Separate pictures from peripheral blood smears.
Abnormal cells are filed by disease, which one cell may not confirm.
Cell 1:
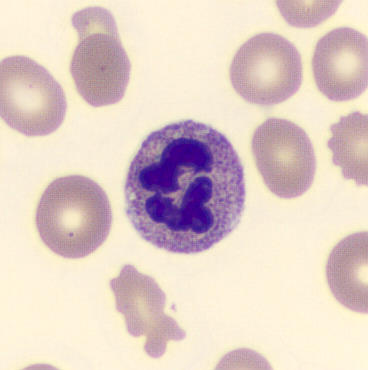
Neutrophil.
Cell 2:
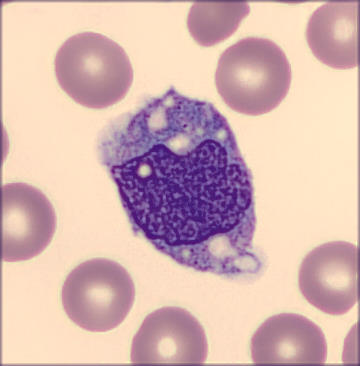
Monocyte.
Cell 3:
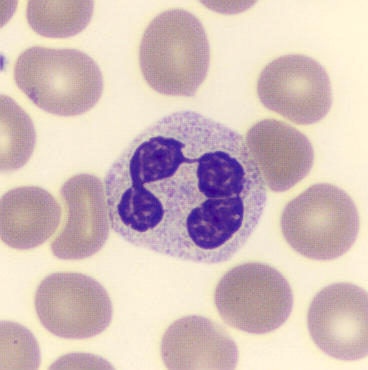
Neutrophil.